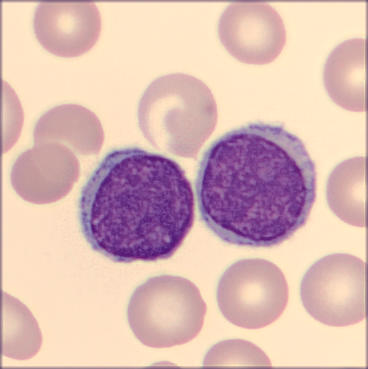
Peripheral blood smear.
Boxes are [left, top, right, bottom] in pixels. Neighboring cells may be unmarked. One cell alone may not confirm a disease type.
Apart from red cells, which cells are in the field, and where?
Marginal zone lymphoma cell: [76, 143, 196, 265]
Marginal zone lymphoma cell: [197, 120, 317, 251]